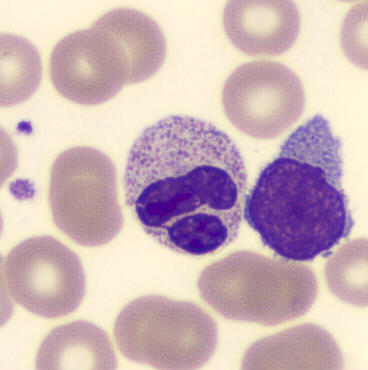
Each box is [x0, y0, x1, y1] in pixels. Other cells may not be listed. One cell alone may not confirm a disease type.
Stained blood film.
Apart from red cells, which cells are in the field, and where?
Neutrophil: [122, 111, 250, 257]
Lymphocyte: [243, 114, 355, 263]